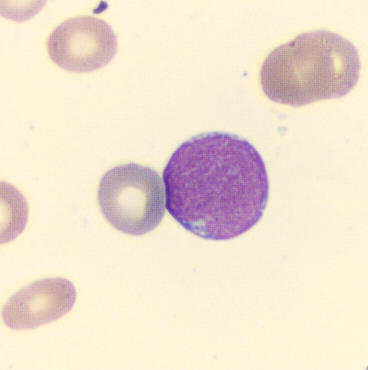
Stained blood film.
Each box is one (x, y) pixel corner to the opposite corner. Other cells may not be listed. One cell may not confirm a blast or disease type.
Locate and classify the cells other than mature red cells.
Lymphoblast: (160, 126) to (272, 242)